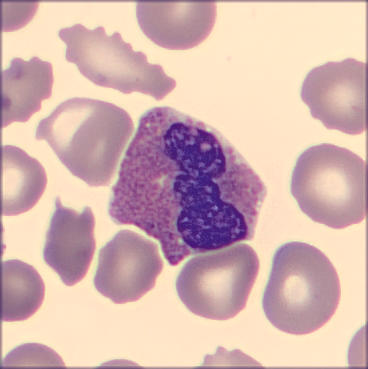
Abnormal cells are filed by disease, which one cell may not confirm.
Blood smear, cell morphology.
This is an eosinophil.